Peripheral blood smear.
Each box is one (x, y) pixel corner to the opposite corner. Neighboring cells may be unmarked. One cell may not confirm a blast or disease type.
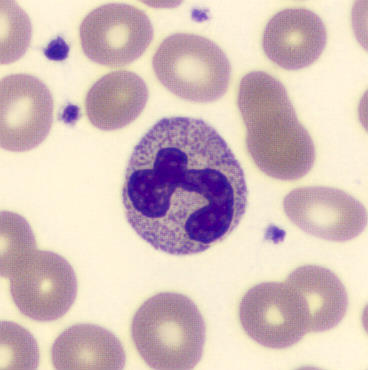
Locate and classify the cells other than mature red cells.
Neutrophil: (120, 114) to (251, 260)